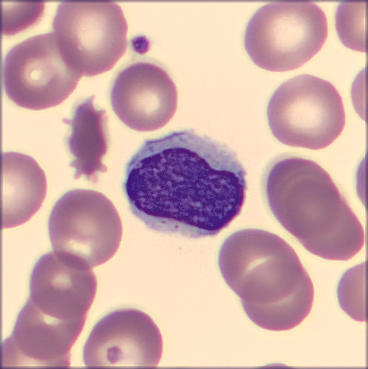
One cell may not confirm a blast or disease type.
Blood smear, cell morphology.
Lymphocyte.